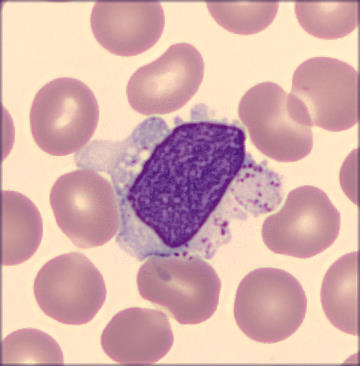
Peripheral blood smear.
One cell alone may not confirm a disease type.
This is a large granular lymphocyte.